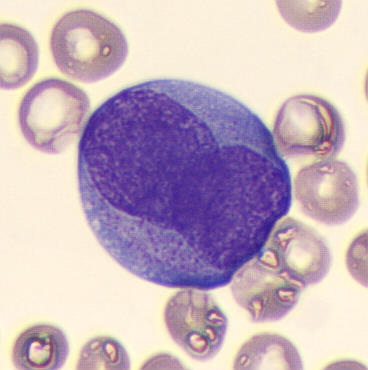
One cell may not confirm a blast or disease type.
Peripheral blood smear.
This is an acute promyelocytic leukemia (AML-M3) cell.